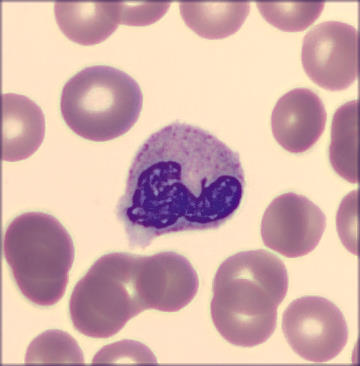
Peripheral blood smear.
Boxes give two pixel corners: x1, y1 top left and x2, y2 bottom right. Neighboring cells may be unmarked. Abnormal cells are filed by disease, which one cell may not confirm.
x1=117 y1=120 x2=246 y2=243: neutrophil